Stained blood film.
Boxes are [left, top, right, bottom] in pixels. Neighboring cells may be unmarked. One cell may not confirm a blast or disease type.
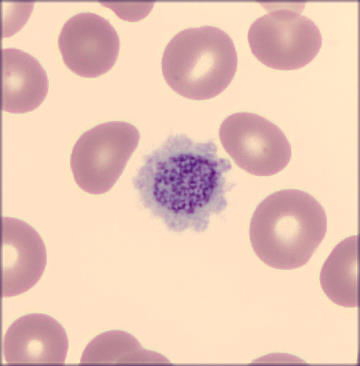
Giant platelet: [134, 133, 228, 233]